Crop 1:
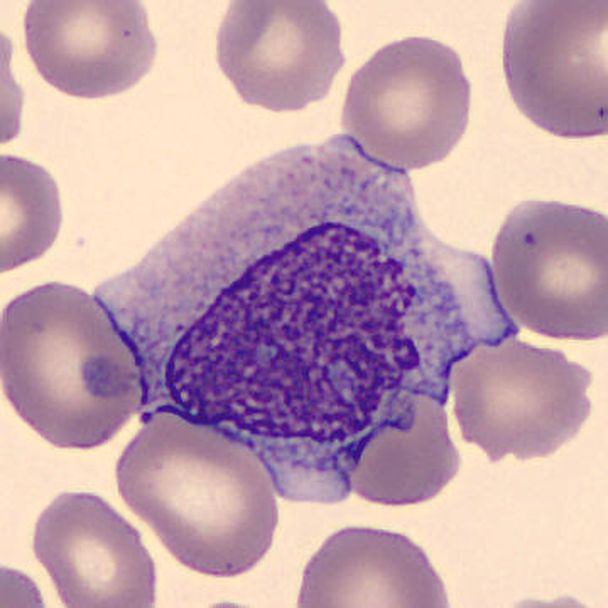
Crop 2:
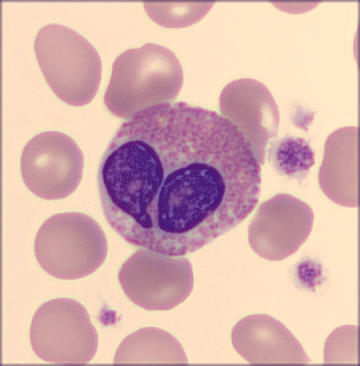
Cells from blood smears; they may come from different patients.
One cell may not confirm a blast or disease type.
Crop 1: myeloblast
Crop 2: eosinophil